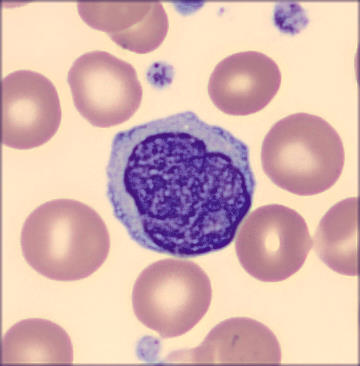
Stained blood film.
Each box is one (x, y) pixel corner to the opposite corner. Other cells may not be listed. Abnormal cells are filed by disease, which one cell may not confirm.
Follicular lymphoma cell: (102, 110) to (254, 259)